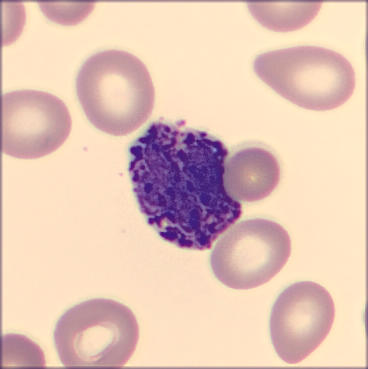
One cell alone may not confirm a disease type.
Peripheral blood smear.
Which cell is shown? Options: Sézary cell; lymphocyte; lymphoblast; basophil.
This is a basophil.